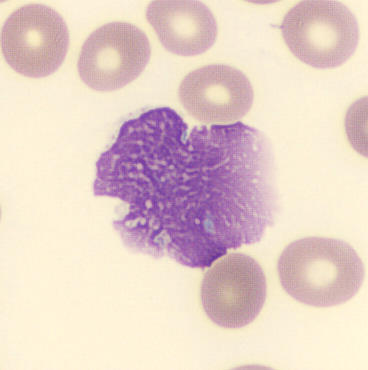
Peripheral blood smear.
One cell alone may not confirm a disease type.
Lysed cell.